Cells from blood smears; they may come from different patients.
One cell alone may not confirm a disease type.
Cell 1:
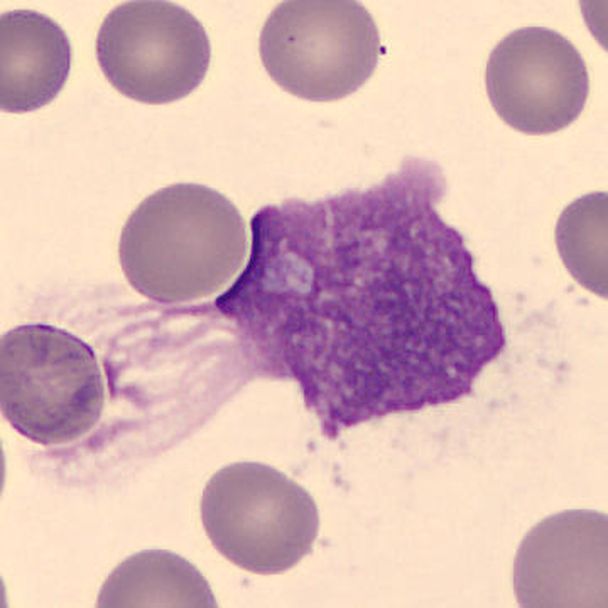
Lysed cell.
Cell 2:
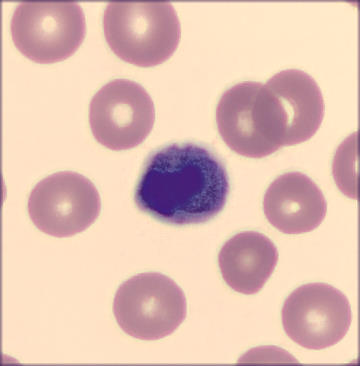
Erythroblast.